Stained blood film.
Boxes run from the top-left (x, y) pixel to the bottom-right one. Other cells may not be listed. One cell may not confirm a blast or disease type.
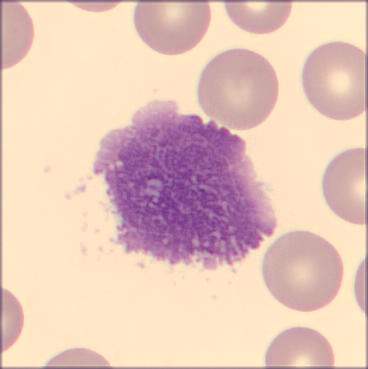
Lysed cell: (92, 102) to (276, 271)